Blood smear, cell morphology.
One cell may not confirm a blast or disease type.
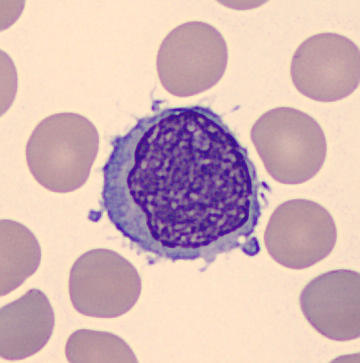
Mantle cell lymphoma cell.